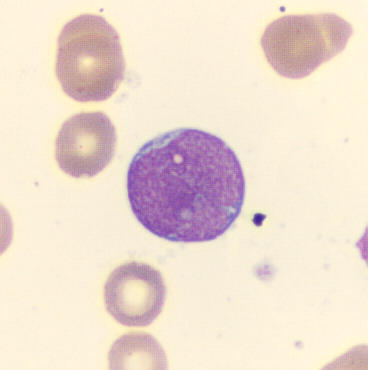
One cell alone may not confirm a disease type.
Peripheral blood smear.
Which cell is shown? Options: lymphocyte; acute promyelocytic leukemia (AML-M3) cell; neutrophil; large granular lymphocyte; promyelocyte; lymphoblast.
Lymphoblast.